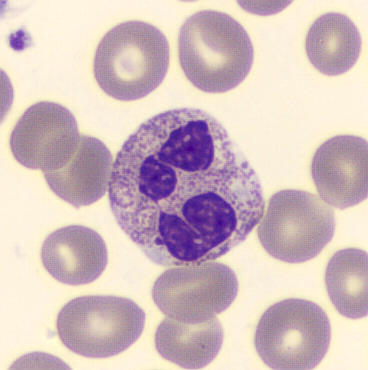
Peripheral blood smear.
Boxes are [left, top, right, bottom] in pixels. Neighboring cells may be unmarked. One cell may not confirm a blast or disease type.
[105, 105, 266, 271]: neutrophil